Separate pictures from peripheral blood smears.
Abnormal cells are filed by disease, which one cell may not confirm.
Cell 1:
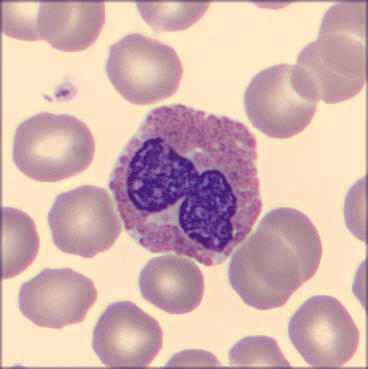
Eosinophil.
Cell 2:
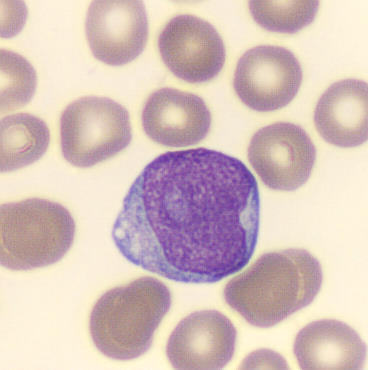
Undifferentiated blast.